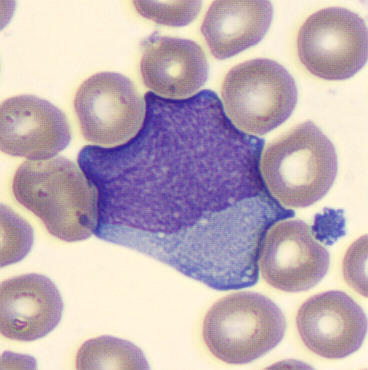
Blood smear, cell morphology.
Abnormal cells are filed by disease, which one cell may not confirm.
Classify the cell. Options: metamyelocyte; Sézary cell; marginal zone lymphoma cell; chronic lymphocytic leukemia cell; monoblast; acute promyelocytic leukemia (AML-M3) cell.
This is a monoblast.